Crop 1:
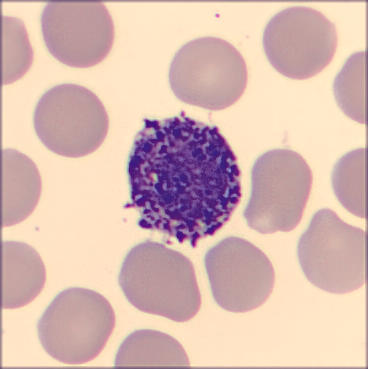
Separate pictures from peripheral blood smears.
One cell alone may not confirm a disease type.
Basophil.
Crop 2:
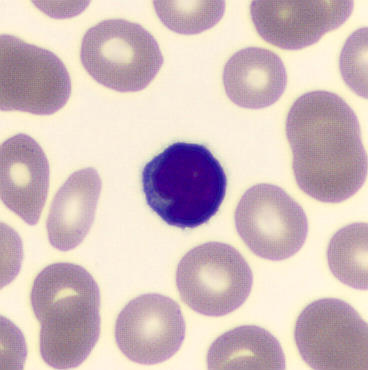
Lymphocyte.
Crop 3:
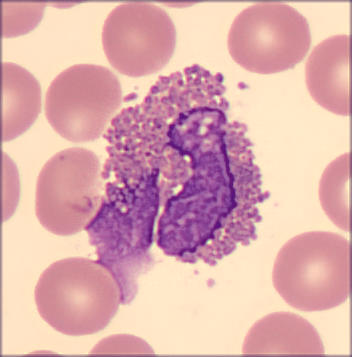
Eosinophil.